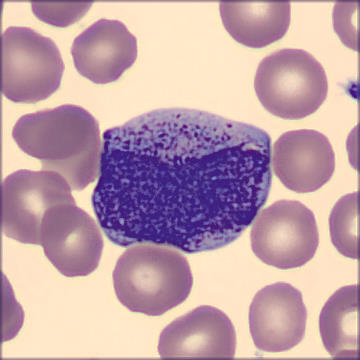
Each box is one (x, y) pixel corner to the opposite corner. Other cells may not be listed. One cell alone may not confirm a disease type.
Blood smear, cell morphology.
(91, 103) to (274, 255): acute promyelocytic leukemia (AML-M3) cell